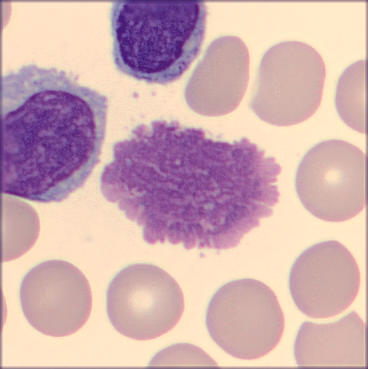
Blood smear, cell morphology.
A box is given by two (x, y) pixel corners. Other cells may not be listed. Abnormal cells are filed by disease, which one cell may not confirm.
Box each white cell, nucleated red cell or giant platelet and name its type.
3 cells are marked: marginal zone lymphoma cell (2) and lysed cell (1).
Marginal zone lymphoma cell: (0, 56)-(85, 203)
Lysed cell: (97, 118)-(280, 253)
Marginal zone lymphoma cell: (107, 0)-(187, 80)